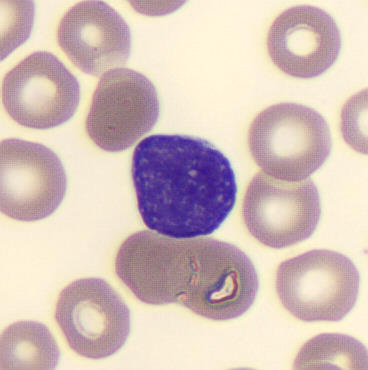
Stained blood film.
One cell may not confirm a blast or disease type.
Cell type: lymphoblast.